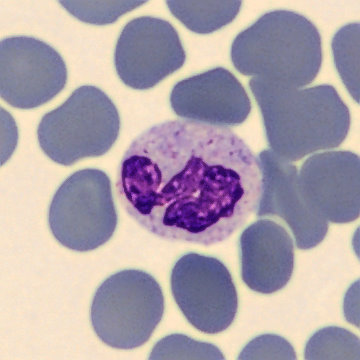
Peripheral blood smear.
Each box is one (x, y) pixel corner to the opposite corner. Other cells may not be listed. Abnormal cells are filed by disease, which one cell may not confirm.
Neutrophil: (115, 117) to (261, 249)